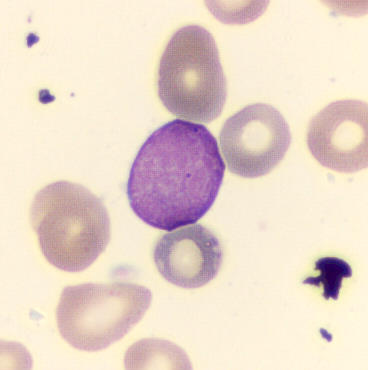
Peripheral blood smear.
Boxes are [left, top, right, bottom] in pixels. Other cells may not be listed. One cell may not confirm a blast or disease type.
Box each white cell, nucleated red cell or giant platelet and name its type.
Lymphoblast: [124, 115, 225, 230]